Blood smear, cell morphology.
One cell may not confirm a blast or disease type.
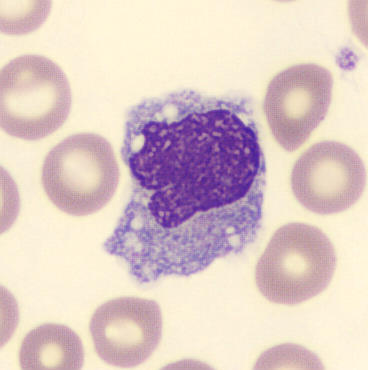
Monocyte.